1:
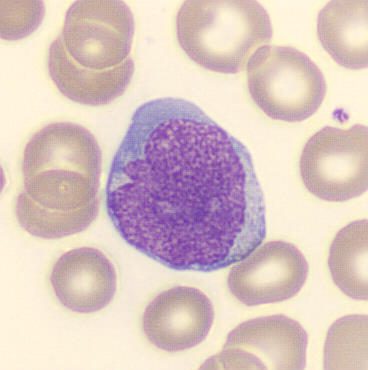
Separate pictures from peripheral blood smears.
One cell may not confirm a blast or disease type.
Myeloblast.
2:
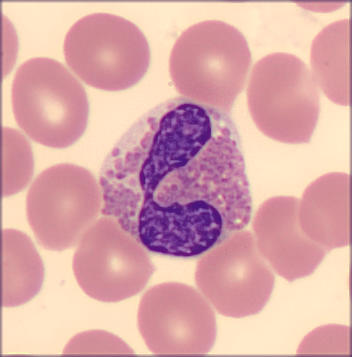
Eosinophil.
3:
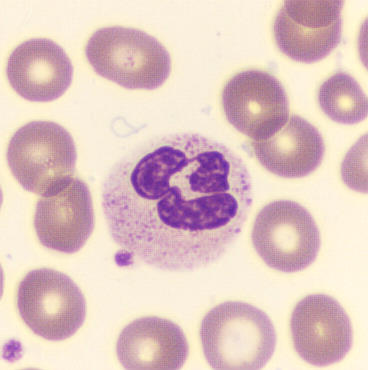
Neutrophil.